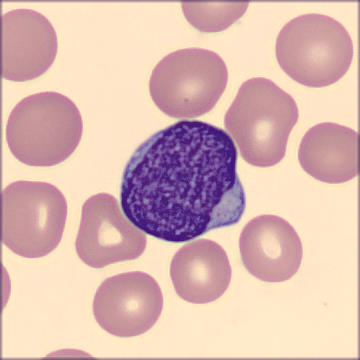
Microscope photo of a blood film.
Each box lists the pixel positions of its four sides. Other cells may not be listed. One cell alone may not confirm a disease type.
Undifferentiated blast: left=119, top=118, right=246, bottom=244